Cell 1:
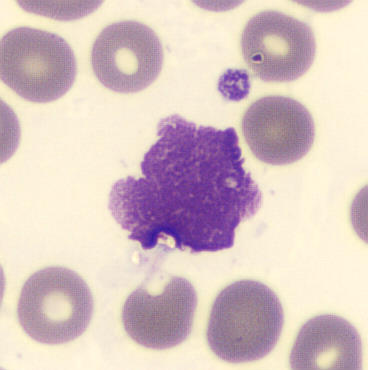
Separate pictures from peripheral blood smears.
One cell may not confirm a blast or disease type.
Lysed cell.
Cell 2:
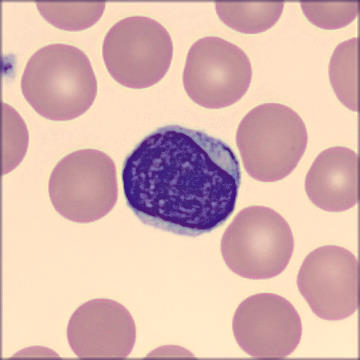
Chronic lymphocytic leukemia cell.
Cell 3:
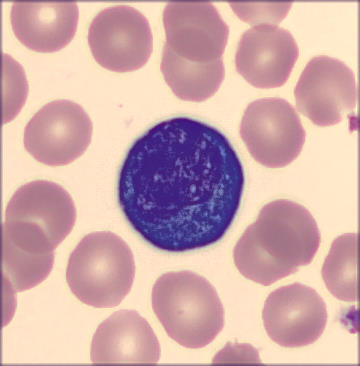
Hyperbasophilic/activated lymphocyte.
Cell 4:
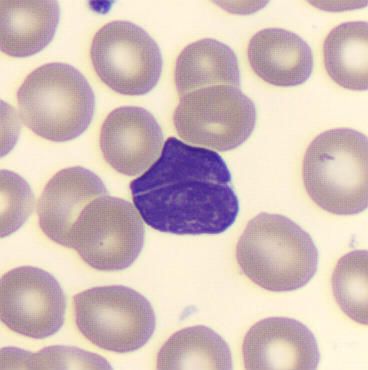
Follicular lymphoma cell.
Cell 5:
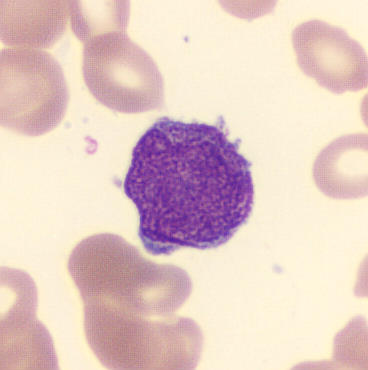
Acute promyelocytic leukemia (AML-M3) cell.
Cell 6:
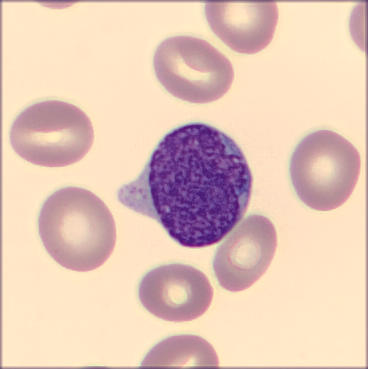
Lymphoblast.